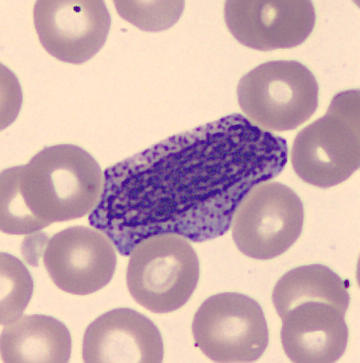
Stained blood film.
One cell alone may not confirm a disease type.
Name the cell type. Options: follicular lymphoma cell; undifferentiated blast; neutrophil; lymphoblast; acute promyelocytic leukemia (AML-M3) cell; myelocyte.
This is a myelocyte.